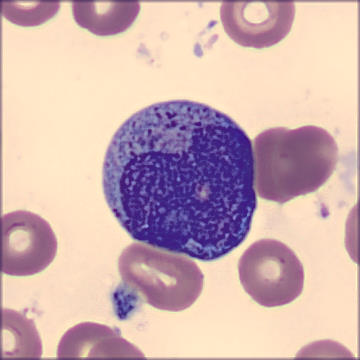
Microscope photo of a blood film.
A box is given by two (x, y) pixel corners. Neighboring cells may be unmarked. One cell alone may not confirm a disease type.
Acute promyelocytic leukemia (AML-M3) cell: (99, 97)-(257, 264)